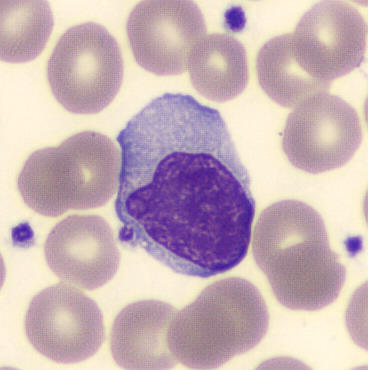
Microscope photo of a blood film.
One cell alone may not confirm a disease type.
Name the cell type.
This is a hyperbasophilic/activated lymphocyte.